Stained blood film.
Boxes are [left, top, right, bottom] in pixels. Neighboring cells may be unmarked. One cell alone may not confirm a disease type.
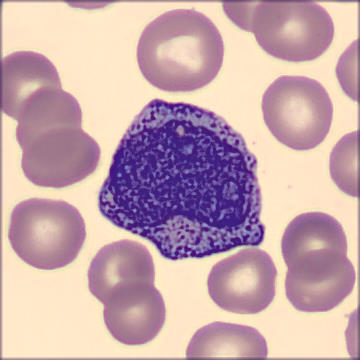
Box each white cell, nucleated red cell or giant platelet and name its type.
Acute promyelocytic leukemia (AML-M3) cell: [96, 98, 267, 262]